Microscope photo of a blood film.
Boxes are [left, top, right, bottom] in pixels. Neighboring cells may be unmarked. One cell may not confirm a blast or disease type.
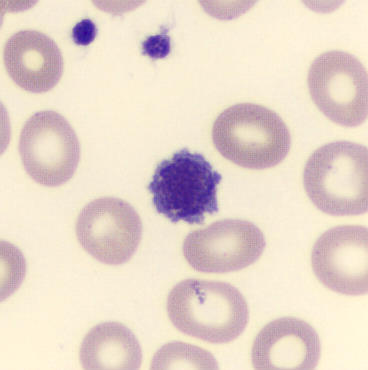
Giant platelet: [146, 148, 224, 226]